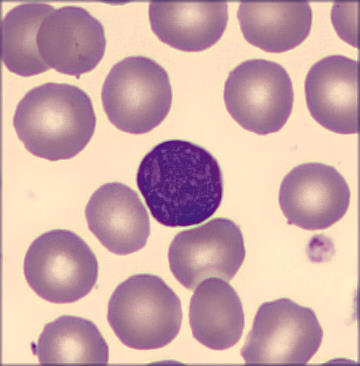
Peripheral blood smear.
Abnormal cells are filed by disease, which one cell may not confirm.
The cell is a follicular lymphoma cell.